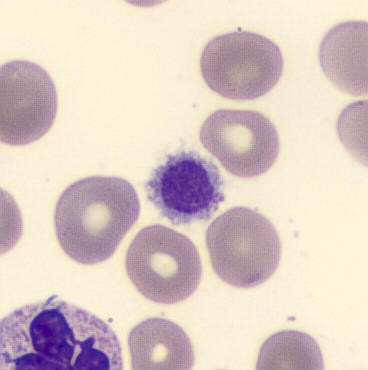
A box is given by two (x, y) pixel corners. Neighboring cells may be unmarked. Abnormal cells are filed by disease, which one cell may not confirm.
Peripheral blood smear.
(144, 151)-(225, 225): giant platelet